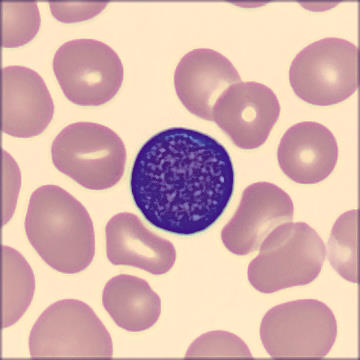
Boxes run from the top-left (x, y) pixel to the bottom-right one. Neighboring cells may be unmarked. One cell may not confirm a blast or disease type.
Blood smear, cell morphology.
Undifferentiated blast: (128, 124) to (236, 236)